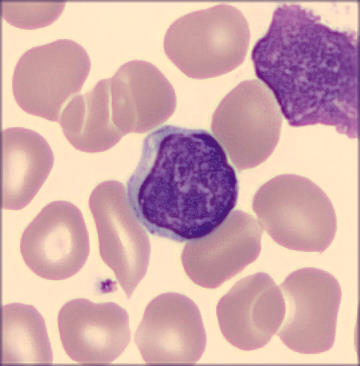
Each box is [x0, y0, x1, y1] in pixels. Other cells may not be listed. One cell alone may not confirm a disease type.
Stained blood film.
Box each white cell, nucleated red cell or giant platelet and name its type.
Chronic lymphocytic leukemia cell: [126, 123, 238, 243]
Lysed cell: [259, 0, 347, 189]